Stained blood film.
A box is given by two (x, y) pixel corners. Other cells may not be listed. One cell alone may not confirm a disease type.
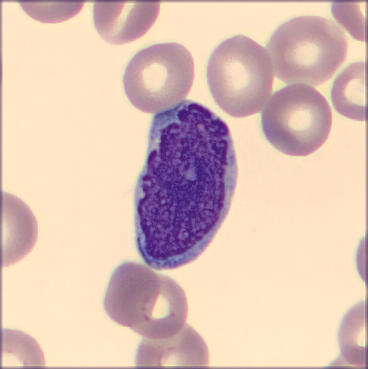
(130, 100)-(240, 269): myeloblast